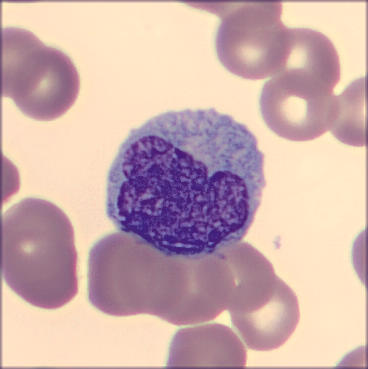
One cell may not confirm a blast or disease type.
Microscope photo of a blood film.
Monocyte.